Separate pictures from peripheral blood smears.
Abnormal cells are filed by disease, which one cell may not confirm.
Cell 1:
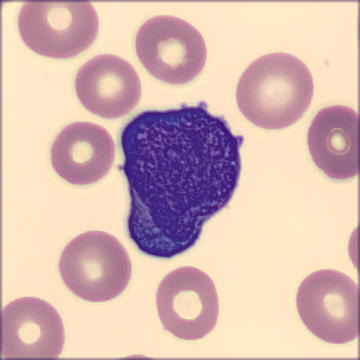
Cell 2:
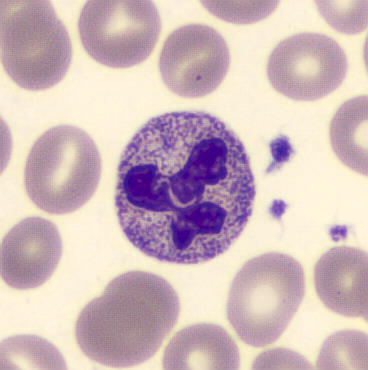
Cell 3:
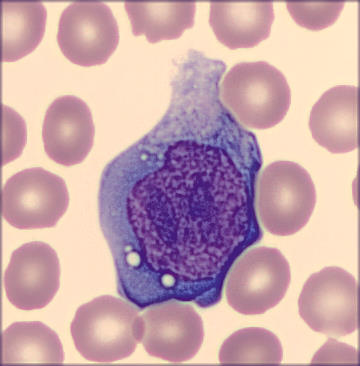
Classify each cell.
Cell 1: acute promyelocytic leukemia (AML-M3) cell
Cell 2: neutrophil
Cell 3: hyperbasophilic/activated lymphocyte